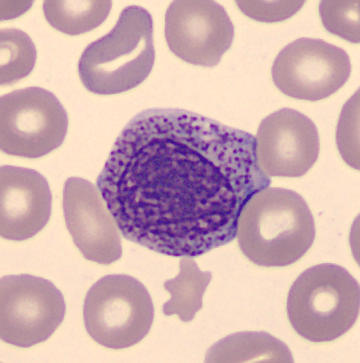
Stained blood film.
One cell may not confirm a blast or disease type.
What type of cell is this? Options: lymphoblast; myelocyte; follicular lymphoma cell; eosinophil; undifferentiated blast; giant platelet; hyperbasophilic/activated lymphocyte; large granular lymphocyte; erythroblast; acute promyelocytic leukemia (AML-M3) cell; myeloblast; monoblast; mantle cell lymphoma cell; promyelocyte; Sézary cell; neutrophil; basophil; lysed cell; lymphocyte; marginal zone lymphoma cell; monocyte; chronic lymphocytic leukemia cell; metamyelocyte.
Promyelocyte.